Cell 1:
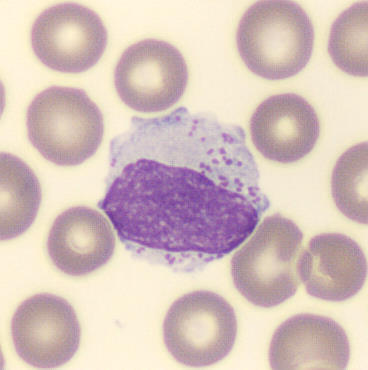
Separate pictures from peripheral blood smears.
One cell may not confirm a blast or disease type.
Large granular lymphocyte.
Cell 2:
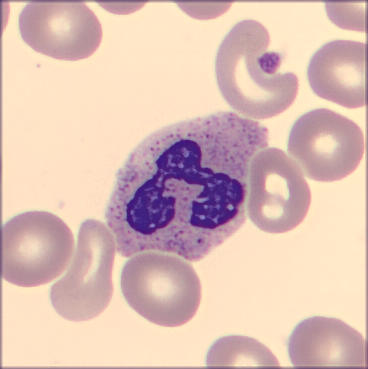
Neutrophil.
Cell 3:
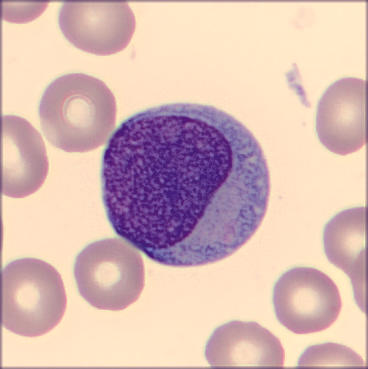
Myeloblast.